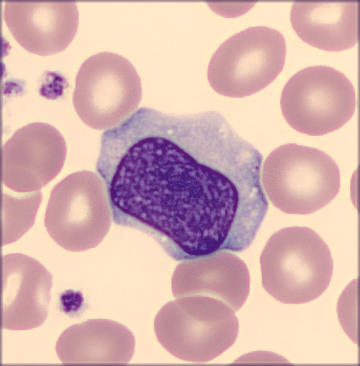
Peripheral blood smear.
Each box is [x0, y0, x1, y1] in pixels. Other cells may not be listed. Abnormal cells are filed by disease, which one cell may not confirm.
[94, 106, 269, 261]: hyperbasophilic/activated lymphocyte